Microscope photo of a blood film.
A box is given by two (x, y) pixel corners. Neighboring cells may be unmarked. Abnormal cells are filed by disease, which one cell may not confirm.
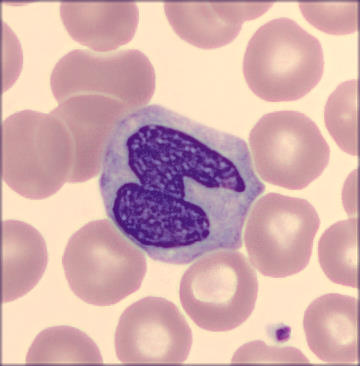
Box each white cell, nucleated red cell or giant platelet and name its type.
Monocyte: (97, 105)-(261, 265)